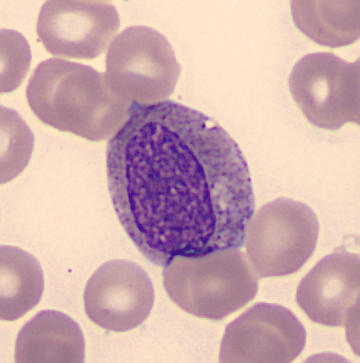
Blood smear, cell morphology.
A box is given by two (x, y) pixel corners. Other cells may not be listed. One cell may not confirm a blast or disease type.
(102, 97)-(254, 267): myelocyte